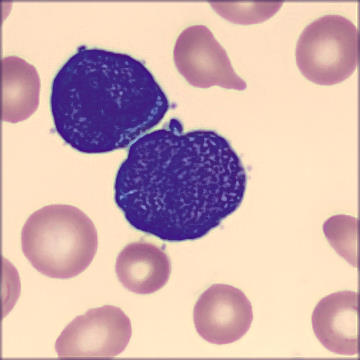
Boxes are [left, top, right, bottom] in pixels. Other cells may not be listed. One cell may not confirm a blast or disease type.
Blood smear, cell morphology.
Acute promyelocytic leukemia (AML-M3) cell: [49, 43, 167, 154]
Acute promyelocytic leukemia (AML-M3) cell: [113, 119, 249, 243]